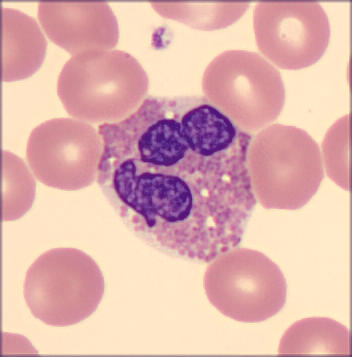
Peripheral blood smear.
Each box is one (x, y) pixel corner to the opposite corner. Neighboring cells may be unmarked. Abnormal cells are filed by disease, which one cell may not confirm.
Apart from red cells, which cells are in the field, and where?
Eosinophil: (95, 93) to (257, 264)